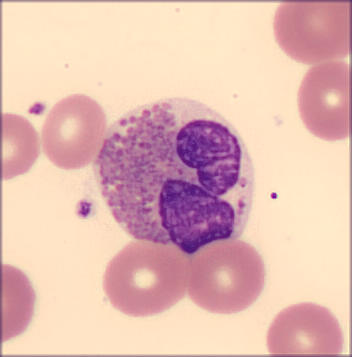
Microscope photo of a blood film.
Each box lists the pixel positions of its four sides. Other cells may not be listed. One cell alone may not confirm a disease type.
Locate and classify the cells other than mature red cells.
Eosinophil: left=95, top=95, right=255, bottom=256